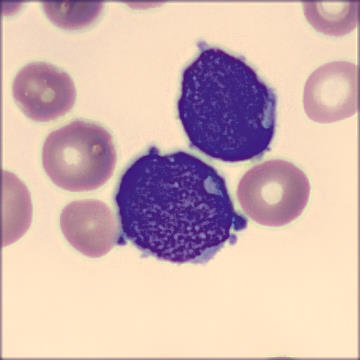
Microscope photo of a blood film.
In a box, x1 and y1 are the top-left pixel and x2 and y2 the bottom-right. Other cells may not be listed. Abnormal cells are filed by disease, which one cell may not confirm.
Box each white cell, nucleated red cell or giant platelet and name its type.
Undifferentiated blast: x1=112 y1=145 x2=237 y2=267
Undifferentiated blast: x1=175 y1=42 x2=279 y2=163